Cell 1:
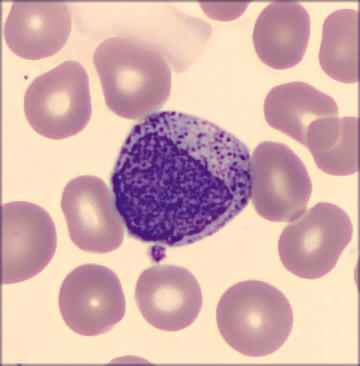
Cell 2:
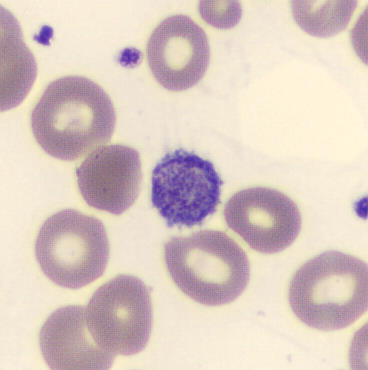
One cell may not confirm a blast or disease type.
Separate pictures from peripheral blood smears.
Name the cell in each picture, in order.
Cell 1: myelocyte
Cell 2: giant platelet